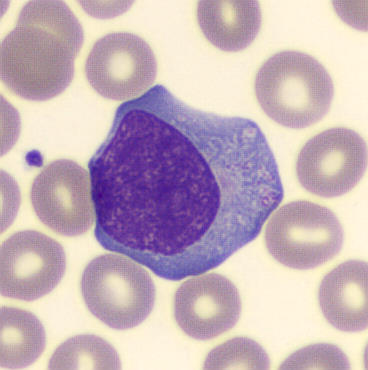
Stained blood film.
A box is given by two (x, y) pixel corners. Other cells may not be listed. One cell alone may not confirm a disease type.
(87, 83)-(284, 281): hyperbasophilic/activated lymphocyte